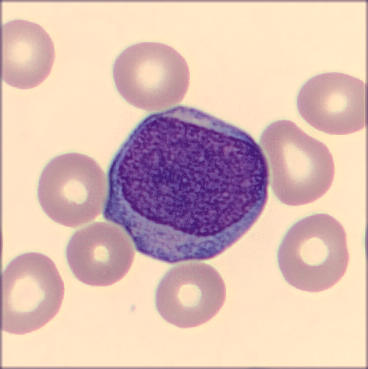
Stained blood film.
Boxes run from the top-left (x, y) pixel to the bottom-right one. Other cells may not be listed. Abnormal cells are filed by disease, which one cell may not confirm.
Myeloblast: (102, 103) to (270, 263)